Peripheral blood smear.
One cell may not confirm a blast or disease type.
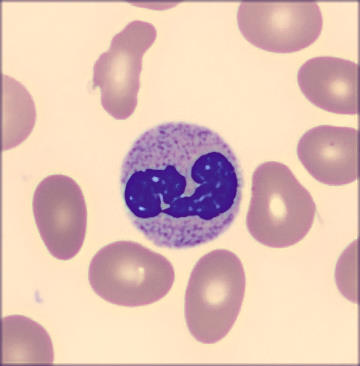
Neutrophil.